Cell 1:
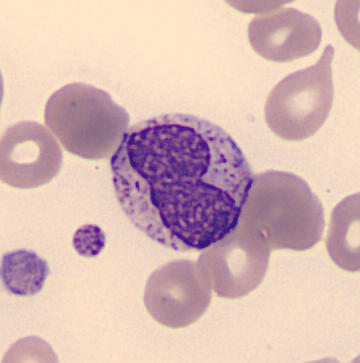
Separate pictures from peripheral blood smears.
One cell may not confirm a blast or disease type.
Metamyelocyte.
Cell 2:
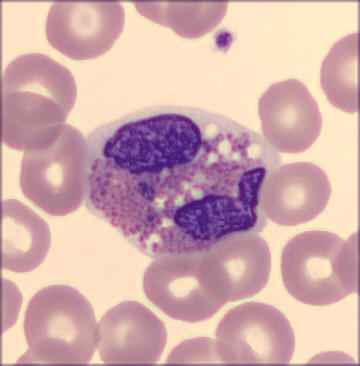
Eosinophil.